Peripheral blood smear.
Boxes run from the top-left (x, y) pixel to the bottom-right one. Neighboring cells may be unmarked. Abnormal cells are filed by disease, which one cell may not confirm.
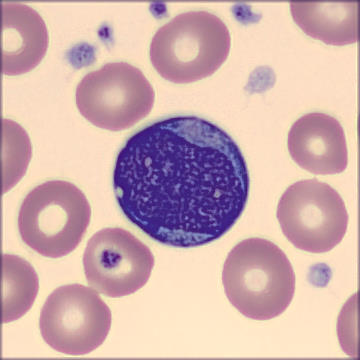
Myeloblast: (110, 113) to (252, 251)